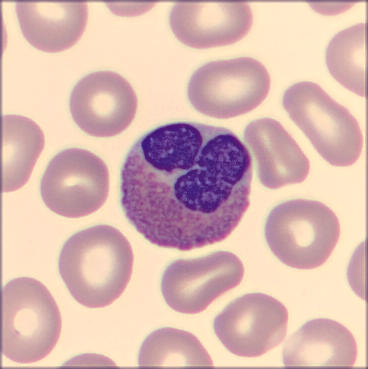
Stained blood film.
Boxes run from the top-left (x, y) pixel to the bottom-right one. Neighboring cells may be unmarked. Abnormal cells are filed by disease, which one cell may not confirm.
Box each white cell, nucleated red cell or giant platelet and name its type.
Eosinophil: (117, 118) to (255, 252)